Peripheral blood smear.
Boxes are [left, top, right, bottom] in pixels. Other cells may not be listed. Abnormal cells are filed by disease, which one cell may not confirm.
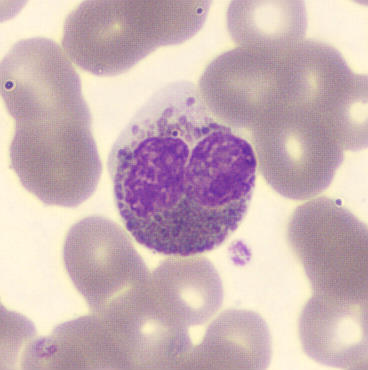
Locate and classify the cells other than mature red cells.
Eosinophil: [105, 86, 258, 257]